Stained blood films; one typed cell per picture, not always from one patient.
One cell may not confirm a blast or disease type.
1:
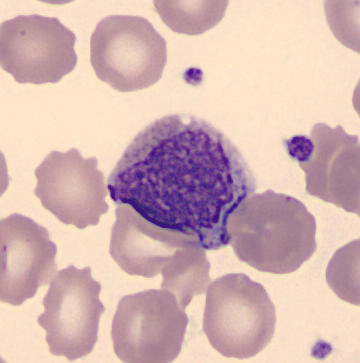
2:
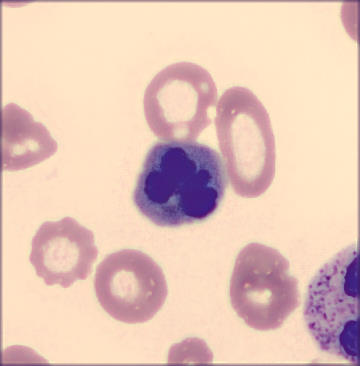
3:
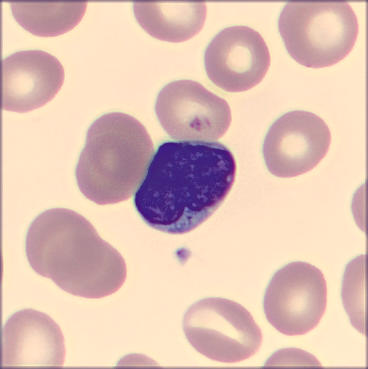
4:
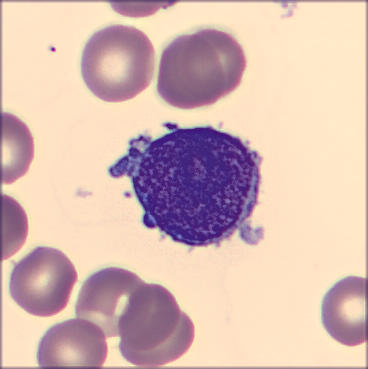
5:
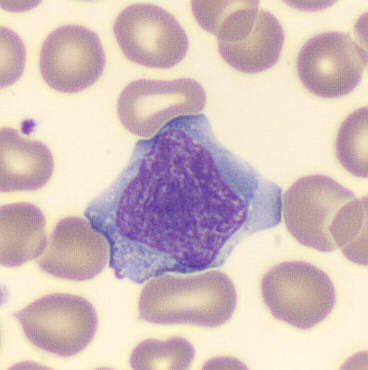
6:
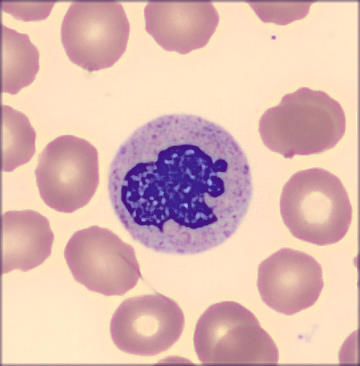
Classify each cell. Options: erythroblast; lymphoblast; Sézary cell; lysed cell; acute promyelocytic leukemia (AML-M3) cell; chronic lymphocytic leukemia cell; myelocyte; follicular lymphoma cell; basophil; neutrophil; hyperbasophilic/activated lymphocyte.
1: myelocyte
2: erythroblast
3: chronic lymphocytic leukemia cell
4: lymphoblast
5: hyperbasophilic/activated lymphocyte
6: neutrophil